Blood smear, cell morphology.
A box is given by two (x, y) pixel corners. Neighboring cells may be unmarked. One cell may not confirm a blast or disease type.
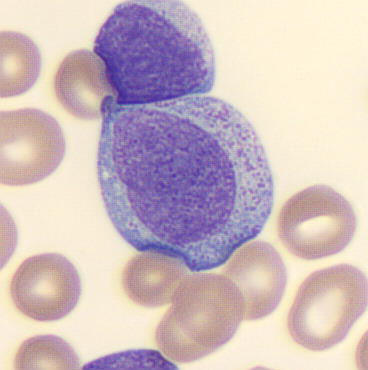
(91, 83)-(278, 271): myeloblast
(94, 5)-(215, 104): myeloblast